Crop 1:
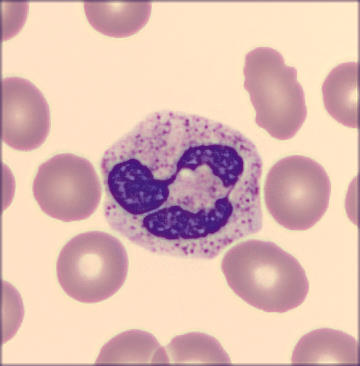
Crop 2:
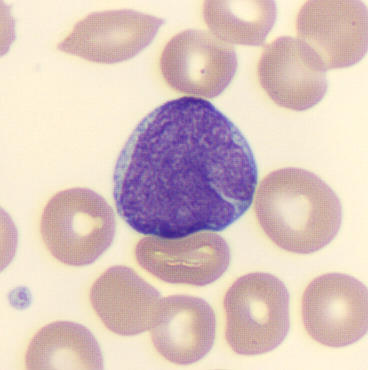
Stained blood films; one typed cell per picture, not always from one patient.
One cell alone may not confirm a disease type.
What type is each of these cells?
Crop 1: neutrophil
Crop 2: lymphoblast